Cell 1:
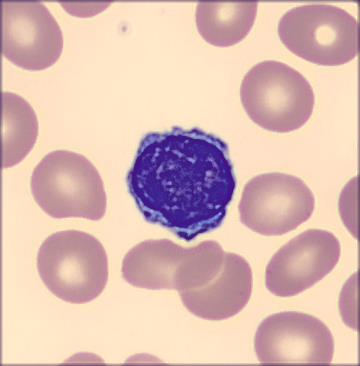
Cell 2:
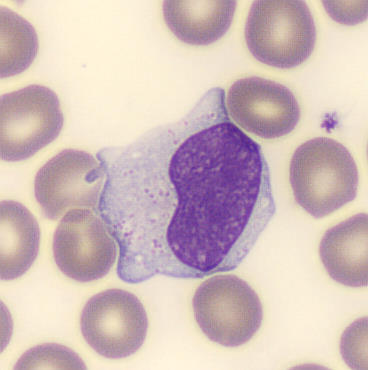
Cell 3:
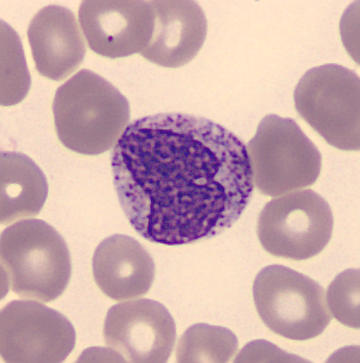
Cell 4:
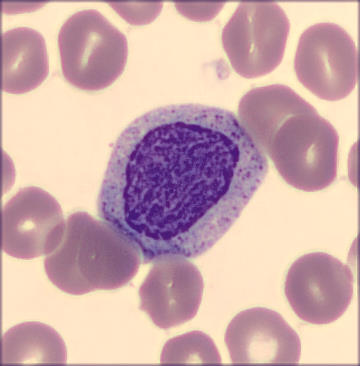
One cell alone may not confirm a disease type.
Stained blood films; one typed cell per picture, not always from one patient.
Cell 1: lymphocyte
Cell 2: large granular lymphocyte
Cell 3: metamyelocyte
Cell 4: myelocyte